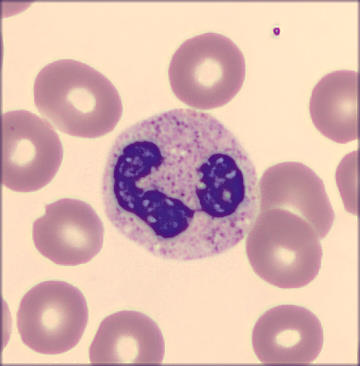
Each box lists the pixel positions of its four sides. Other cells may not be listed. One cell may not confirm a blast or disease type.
Blood smear, cell morphology.
Neutrophil: left=100, top=107, right=256, bottom=263